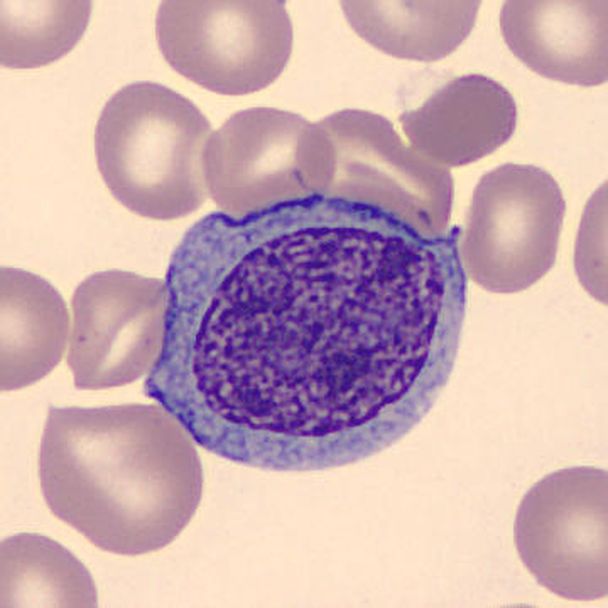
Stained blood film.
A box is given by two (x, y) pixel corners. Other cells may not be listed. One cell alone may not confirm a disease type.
(143, 177)-(474, 478): monoblast